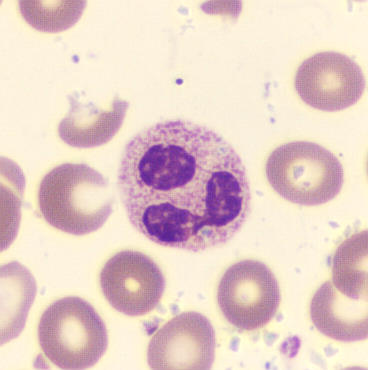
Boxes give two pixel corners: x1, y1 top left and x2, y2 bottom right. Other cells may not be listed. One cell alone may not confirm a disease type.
Stained blood film.
Neutrophil: x1=115 y1=117 x2=254 y2=254